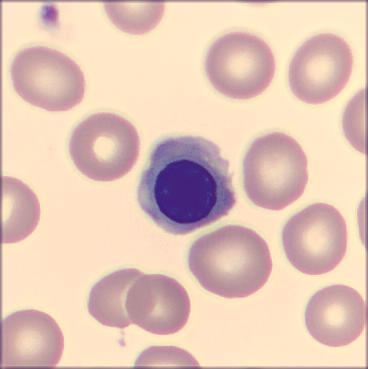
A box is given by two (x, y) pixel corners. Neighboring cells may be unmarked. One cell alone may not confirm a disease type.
Peripheral blood smear.
Erythroblast: (136, 133)-(234, 236)